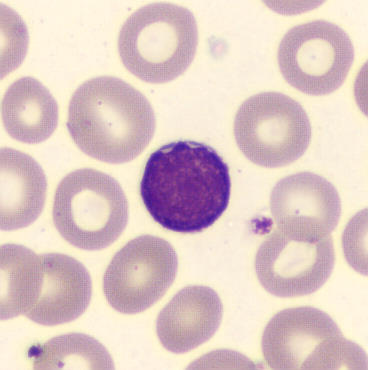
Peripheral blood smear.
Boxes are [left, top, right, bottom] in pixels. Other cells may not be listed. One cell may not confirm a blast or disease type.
Mantle cell lymphoma cell: [139, 136, 232, 234]